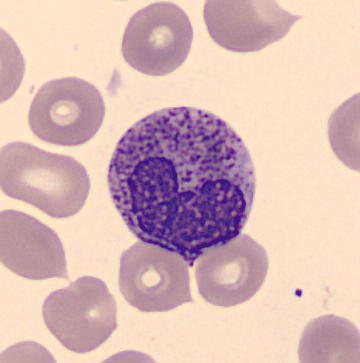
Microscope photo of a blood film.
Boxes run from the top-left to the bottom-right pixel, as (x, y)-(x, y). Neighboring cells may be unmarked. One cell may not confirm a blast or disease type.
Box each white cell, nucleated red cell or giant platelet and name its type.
Metamyelocyte: (105, 105)-(258, 266)